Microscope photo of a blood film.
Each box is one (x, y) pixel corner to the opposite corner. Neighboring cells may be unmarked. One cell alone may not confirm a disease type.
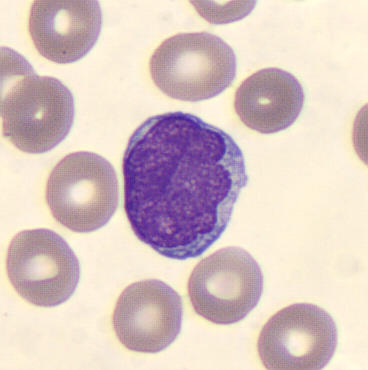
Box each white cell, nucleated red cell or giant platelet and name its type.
Myeloblast: (116, 105) to (250, 263)